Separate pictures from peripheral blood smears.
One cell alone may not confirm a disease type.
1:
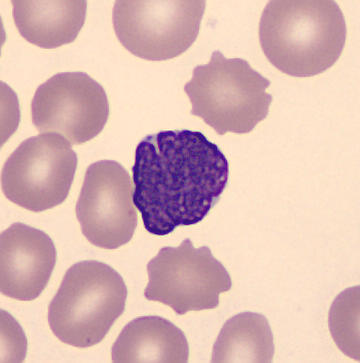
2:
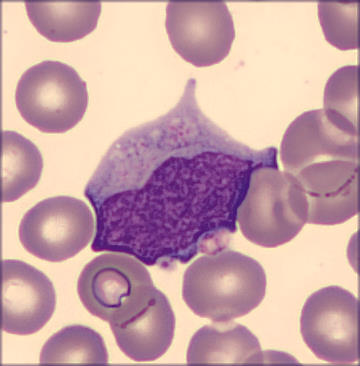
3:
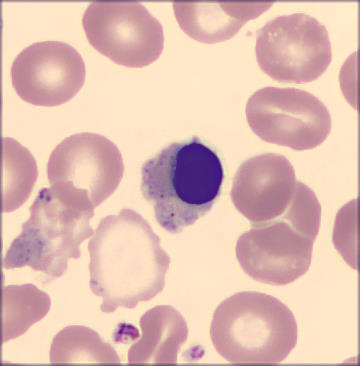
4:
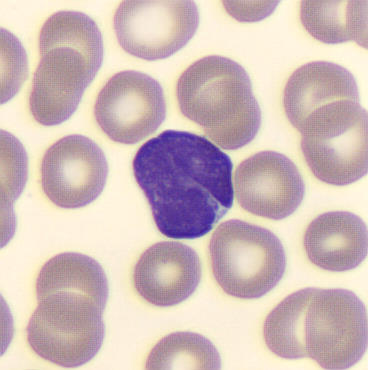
1: follicular lymphoma cell
2: hyperbasophilic/activated lymphocyte
3: erythroblast
4: follicular lymphoma cell